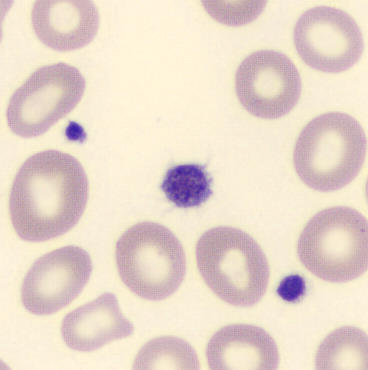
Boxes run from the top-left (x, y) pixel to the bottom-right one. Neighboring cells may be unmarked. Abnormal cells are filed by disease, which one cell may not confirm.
Microscope photo of a blood film.
Giant platelet: (148, 159) to (218, 212)